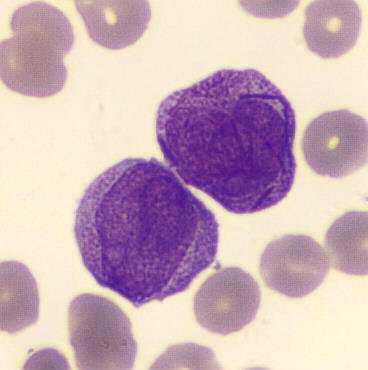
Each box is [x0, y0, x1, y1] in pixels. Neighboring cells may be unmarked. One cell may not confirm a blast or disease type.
Blood smear, cell morphology.
[70, 156, 218, 306]: acute promyelocytic leukemia (AML-M3) cell
[153, 65, 299, 217]: acute promyelocytic leukemia (AML-M3) cell